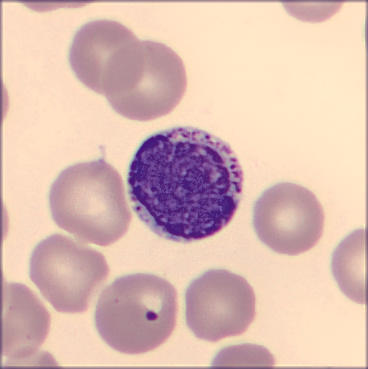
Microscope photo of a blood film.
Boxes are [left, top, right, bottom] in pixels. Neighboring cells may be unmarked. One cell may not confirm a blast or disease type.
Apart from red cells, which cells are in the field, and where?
Basophil: [125, 124, 245, 242]